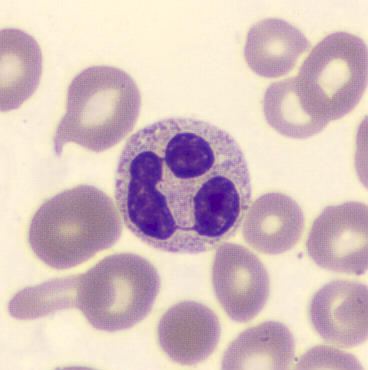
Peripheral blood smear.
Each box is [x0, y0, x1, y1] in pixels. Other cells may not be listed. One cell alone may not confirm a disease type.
[113, 114, 252, 257]: neutrophil